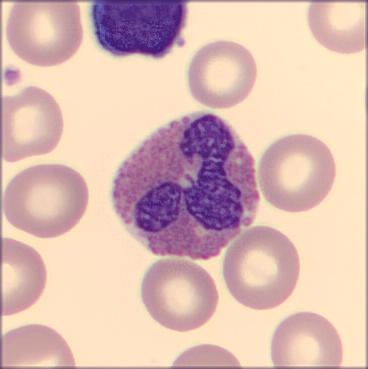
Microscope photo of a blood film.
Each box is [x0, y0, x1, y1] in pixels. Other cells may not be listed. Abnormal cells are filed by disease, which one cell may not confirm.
Eosinophil: [110, 111, 259, 262]